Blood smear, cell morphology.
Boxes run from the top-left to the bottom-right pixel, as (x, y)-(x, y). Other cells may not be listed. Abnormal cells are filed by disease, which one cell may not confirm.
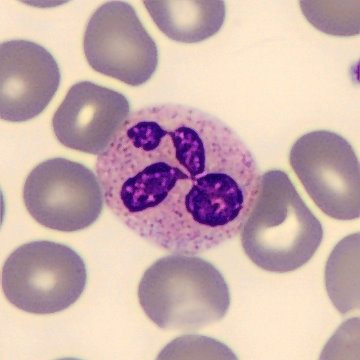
(95, 100)-(260, 257): neutrophil